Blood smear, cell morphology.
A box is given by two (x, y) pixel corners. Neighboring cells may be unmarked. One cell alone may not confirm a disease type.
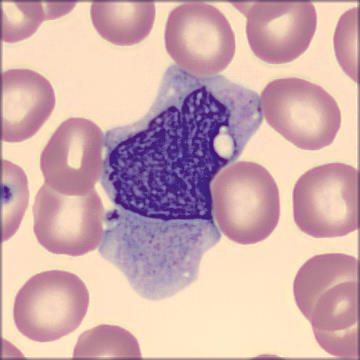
(99, 62)-(264, 296): monocyte